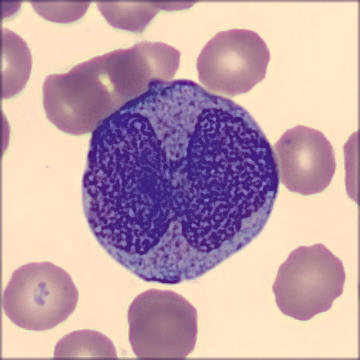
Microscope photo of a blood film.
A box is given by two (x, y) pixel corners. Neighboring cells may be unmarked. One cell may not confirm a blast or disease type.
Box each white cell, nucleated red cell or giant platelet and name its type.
Acute promyelocytic leukemia (AML-M3) cell: (81, 78)-(278, 286)